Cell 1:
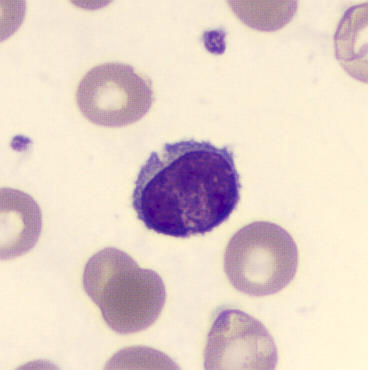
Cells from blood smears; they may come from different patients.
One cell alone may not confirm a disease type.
Lymphocyte.
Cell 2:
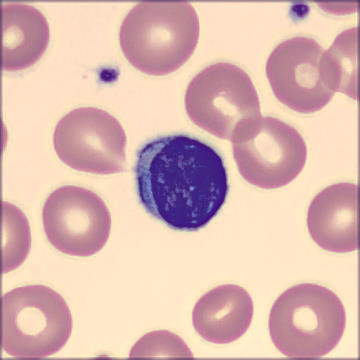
Chronic lymphocytic leukemia cell.
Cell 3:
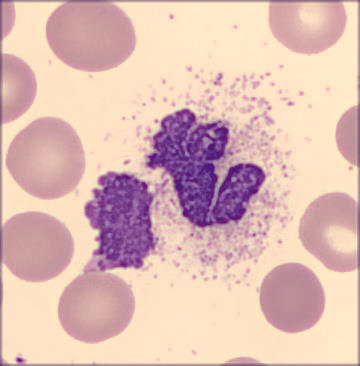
Lysed cell.
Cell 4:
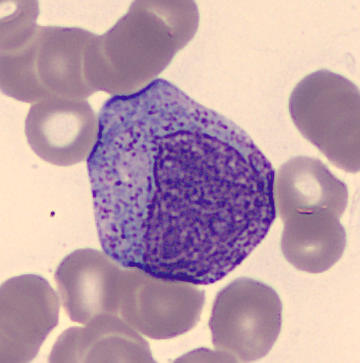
Promyelocyte.
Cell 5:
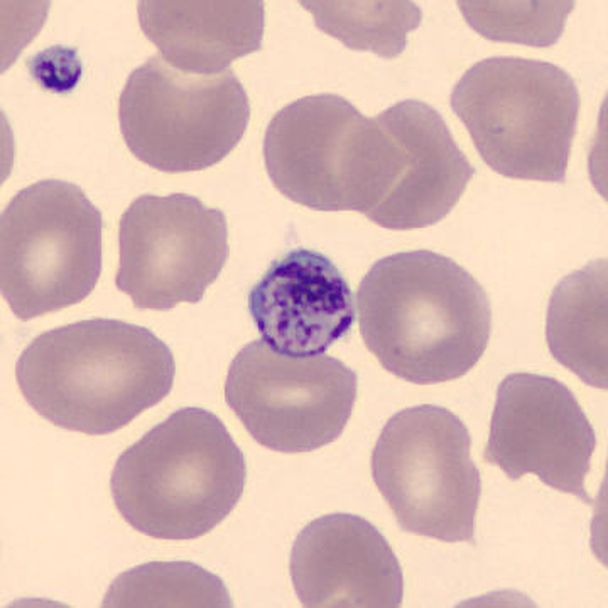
Giant platelet.
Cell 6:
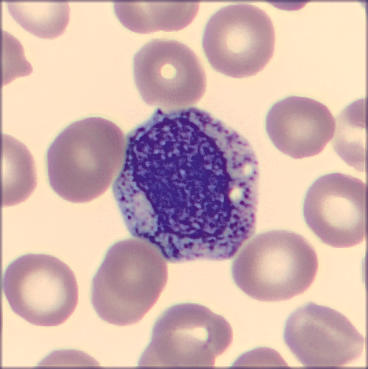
Myelocyte.
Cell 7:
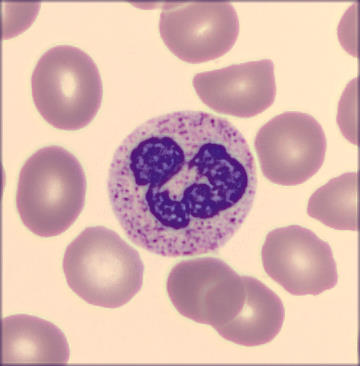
Neutrophil.
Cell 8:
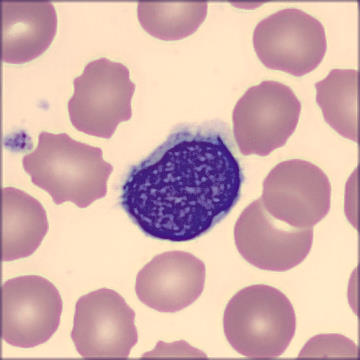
Chronic lymphocytic leukemia cell.